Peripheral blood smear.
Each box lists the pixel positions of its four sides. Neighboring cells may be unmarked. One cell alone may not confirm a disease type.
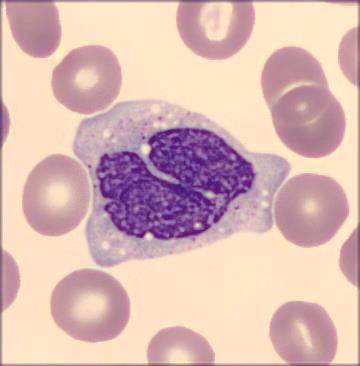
Monocyte: left=72, top=96, right=276, bottom=263